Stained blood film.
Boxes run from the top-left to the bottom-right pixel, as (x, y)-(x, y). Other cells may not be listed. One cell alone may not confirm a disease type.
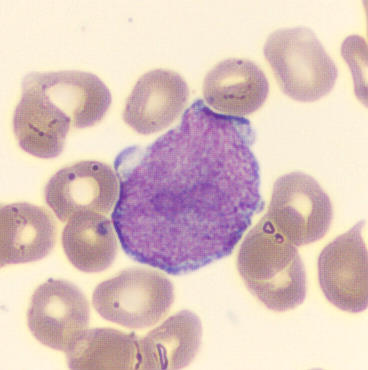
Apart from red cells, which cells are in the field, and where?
Acute promyelocytic leukemia (AML-M3) cell: (109, 100)-(265, 277)